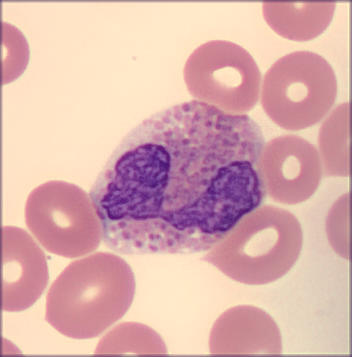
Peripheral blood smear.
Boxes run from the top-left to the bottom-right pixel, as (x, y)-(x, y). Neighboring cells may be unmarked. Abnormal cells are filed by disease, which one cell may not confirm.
Eosinophil: (90, 98)-(266, 256)